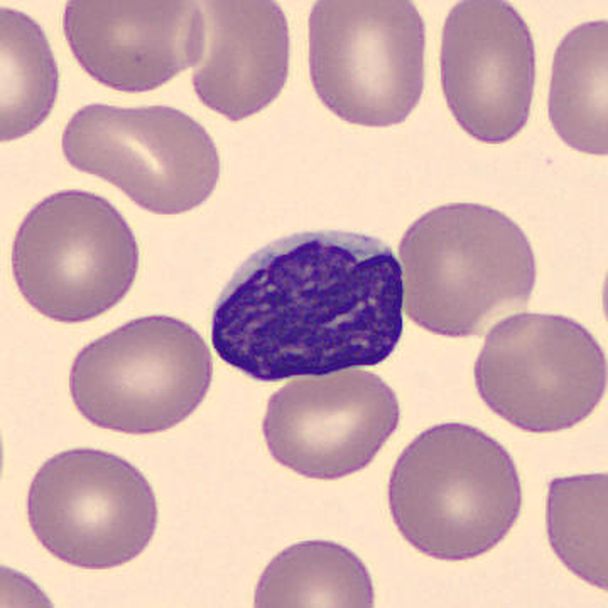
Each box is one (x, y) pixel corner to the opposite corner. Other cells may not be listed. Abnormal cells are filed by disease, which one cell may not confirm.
Peripheral blood smear.
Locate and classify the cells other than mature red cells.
Chronic lymphocytic leukemia cell: (208, 225) to (404, 382)